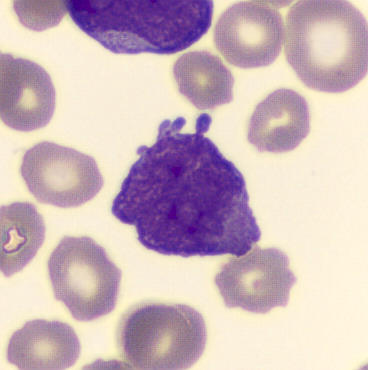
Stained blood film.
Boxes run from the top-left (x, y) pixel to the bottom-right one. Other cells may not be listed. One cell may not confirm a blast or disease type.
Acute promyelocytic leukemia (AML-M3) cell: (109, 115) to (262, 260)